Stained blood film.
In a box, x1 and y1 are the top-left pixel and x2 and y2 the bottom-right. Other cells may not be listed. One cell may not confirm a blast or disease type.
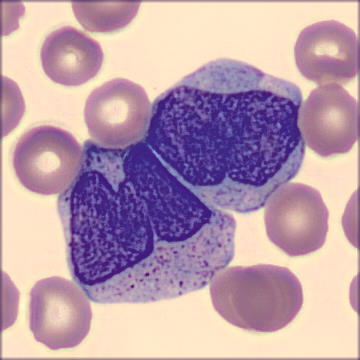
Acute promyelocytic leukemia (AML-M3) cell: x1=59 y1=137 x2=232 y2=305
Acute promyelocytic leukemia (AML-M3) cell: x1=144 y1=59 x2=305 y2=215